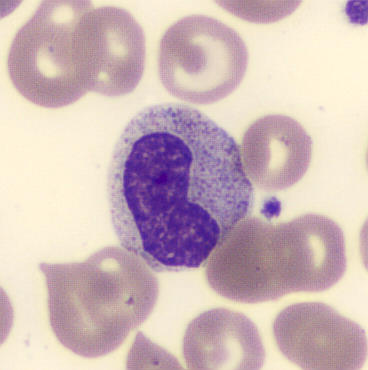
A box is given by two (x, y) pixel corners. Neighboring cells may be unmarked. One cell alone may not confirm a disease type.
Peripheral blood smear.
Metamyelocyte: (103, 102)-(253, 273)